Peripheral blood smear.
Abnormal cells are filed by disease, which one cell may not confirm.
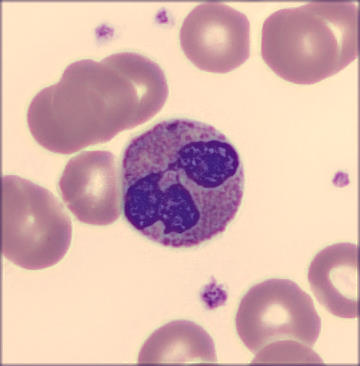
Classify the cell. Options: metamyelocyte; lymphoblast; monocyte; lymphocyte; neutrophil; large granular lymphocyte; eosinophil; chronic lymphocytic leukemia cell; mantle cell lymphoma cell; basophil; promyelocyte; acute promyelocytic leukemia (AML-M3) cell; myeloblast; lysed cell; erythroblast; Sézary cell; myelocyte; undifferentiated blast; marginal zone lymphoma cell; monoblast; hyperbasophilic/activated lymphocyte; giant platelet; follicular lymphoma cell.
Eosinophil.